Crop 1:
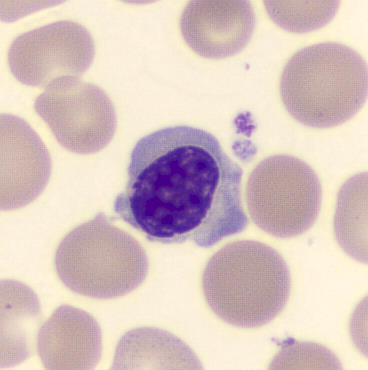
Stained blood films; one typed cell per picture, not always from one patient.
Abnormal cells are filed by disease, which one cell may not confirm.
Erythroblast.
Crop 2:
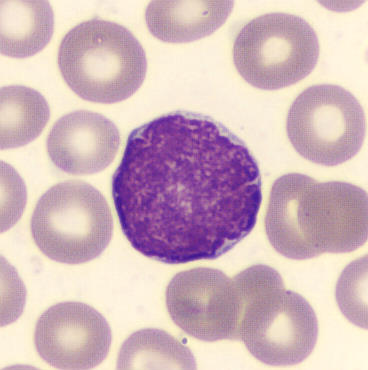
Mantle cell lymphoma cell.
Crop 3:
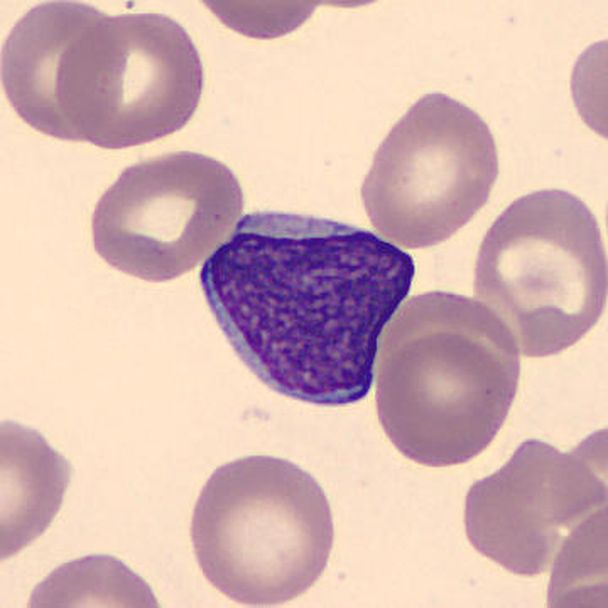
Myeloblast.
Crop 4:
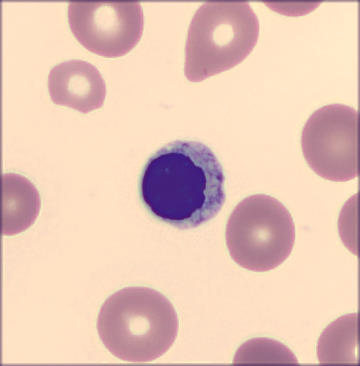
Erythroblast.
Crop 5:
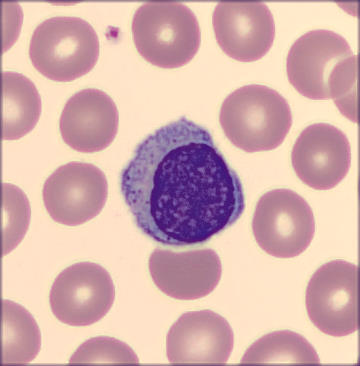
Lymphocyte.
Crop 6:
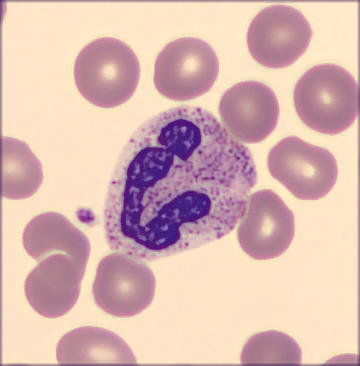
Neutrophil.